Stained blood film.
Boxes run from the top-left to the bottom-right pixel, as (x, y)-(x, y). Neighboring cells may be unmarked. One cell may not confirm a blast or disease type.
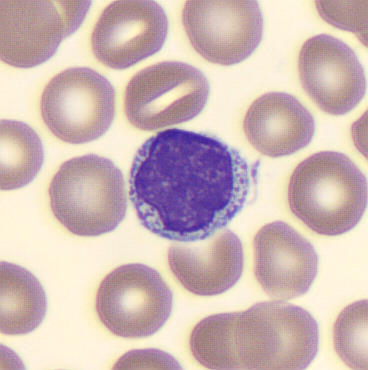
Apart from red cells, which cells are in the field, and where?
Large granular lymphocyte: (126, 124)-(254, 244)